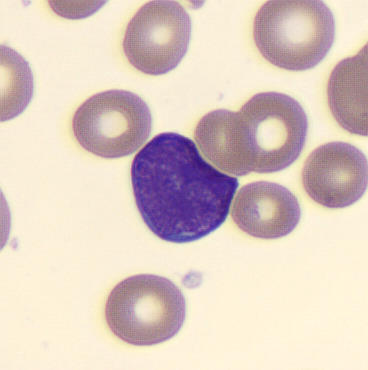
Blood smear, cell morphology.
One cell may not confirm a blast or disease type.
Classified as a lymphoblast.